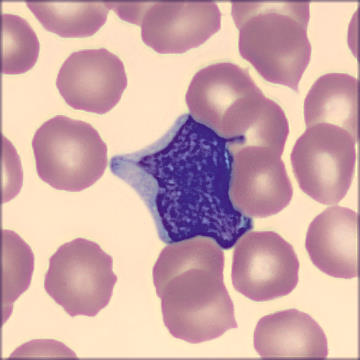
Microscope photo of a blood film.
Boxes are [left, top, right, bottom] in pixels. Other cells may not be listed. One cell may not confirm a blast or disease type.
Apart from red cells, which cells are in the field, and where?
Chronic lymphocytic leukemia cell: [111, 112, 252, 252]